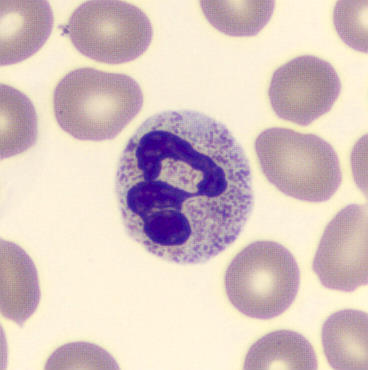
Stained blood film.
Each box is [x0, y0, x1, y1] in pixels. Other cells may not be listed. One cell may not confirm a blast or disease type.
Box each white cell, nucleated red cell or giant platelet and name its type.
Neutrophil: [112, 107, 255, 267]